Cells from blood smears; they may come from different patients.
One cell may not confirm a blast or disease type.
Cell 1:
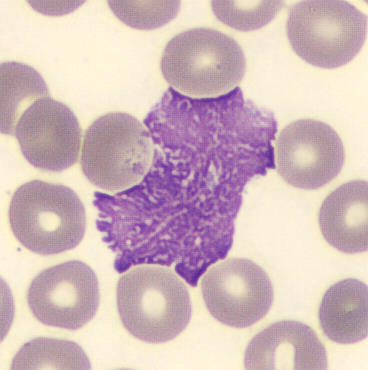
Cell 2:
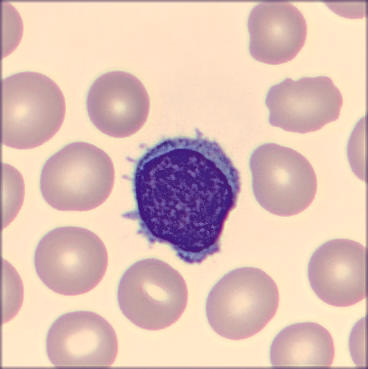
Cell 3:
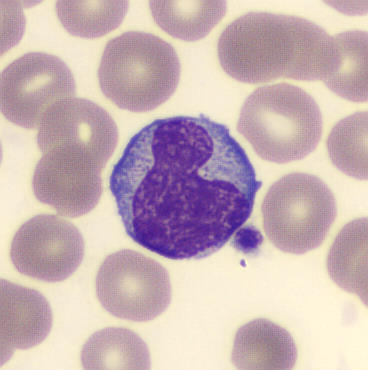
Cell 1: lysed cell
Cell 2: chronic lymphocytic leukemia cell
Cell 3: hyperbasophilic/activated lymphocyte